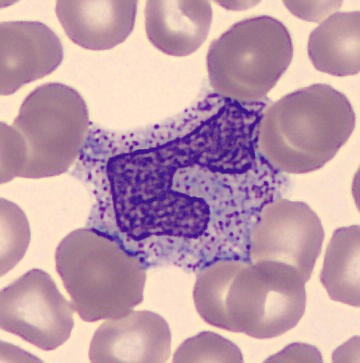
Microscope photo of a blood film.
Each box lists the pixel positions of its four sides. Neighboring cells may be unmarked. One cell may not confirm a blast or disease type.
left=79, top=89, right=286, bottom=276: metamyelocyte